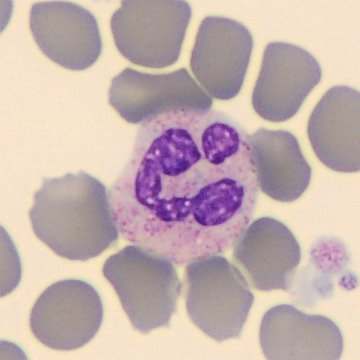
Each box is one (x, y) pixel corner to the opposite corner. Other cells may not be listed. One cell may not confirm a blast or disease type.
Stained blood film.
Neutrophil: (107, 102) to (261, 269)